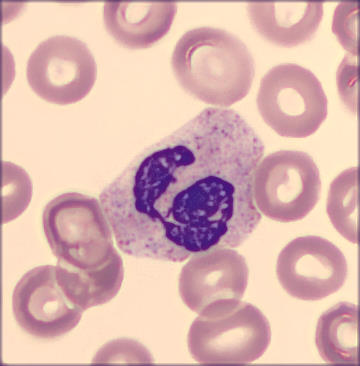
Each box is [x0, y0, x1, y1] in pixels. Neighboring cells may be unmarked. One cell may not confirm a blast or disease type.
Peripheral blood smear.
[99, 107, 267, 265]: neutrophil